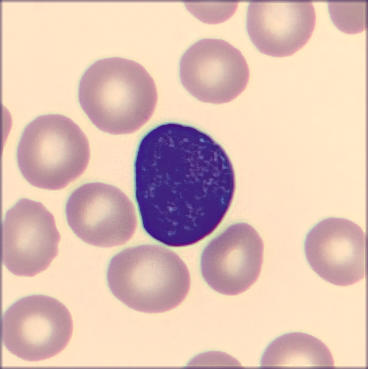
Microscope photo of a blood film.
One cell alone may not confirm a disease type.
Classified as a lymphoblast.